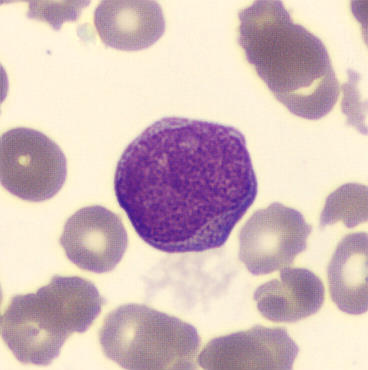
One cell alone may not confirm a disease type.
Blood smear, cell morphology.
The cell is an acute promyelocytic leukemia (AML-M3) cell.